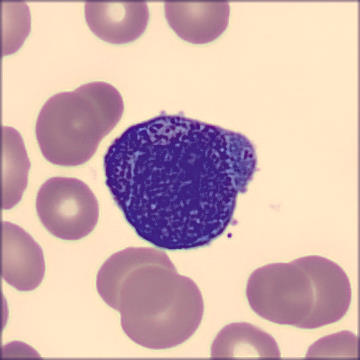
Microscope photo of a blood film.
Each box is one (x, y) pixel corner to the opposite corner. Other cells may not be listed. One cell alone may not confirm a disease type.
Acute promyelocytic leukemia (AML-M3) cell: (100, 110) to (256, 252)